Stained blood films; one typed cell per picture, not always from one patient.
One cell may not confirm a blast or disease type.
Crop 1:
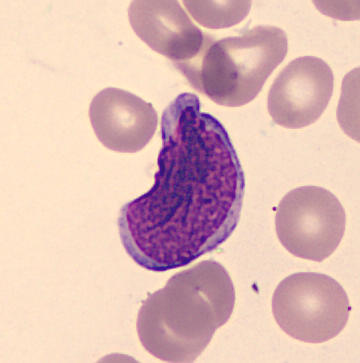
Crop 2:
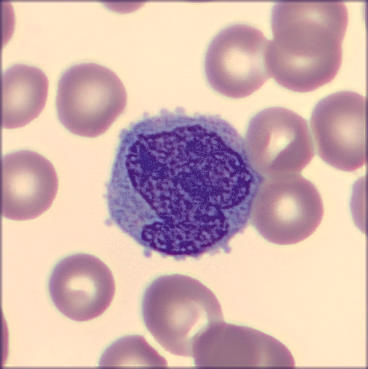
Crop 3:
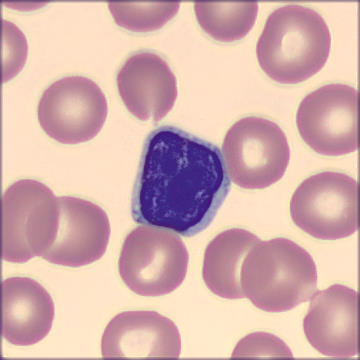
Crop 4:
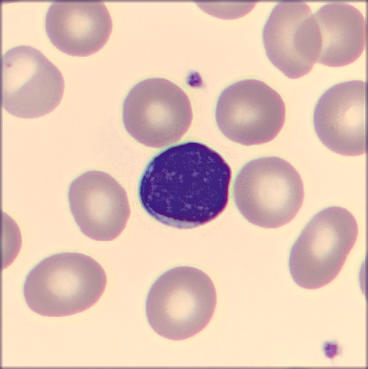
Crop 1: myeloblast
Crop 2: monocyte
Crop 3: chronic lymphocytic leukemia cell
Crop 4: chronic lymphocytic leukemia cell